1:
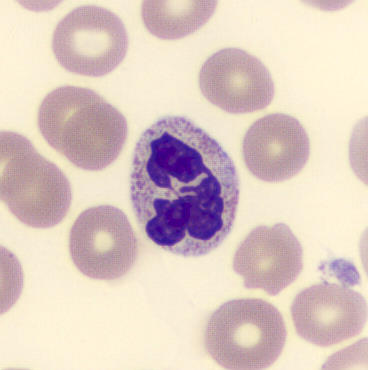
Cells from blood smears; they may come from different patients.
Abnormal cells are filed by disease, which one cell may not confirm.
Neutrophil.
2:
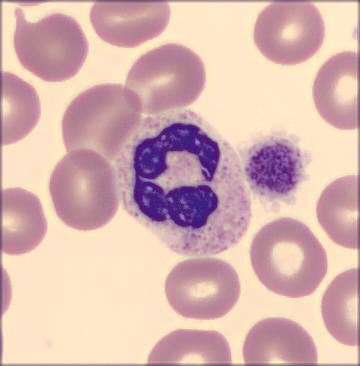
Neutrophil.